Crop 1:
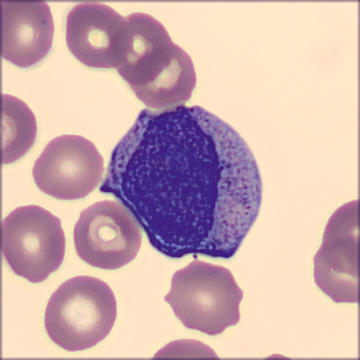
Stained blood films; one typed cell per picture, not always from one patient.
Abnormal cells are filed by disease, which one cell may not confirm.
Acute promyelocytic leukemia (AML-M3) cell.
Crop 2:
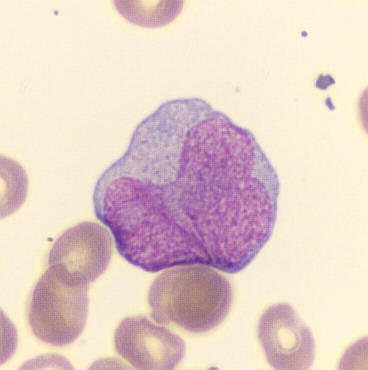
Acute promyelocytic leukemia (AML-M3) cell.
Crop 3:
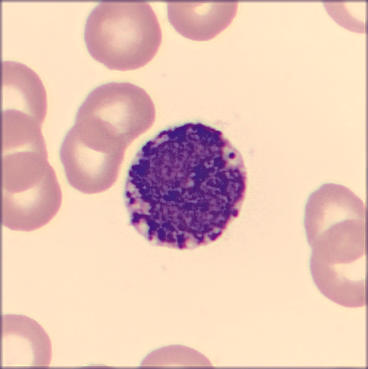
Basophil.
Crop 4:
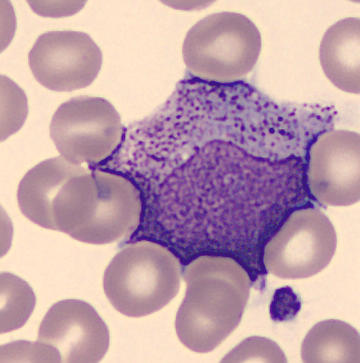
Promyelocyte.
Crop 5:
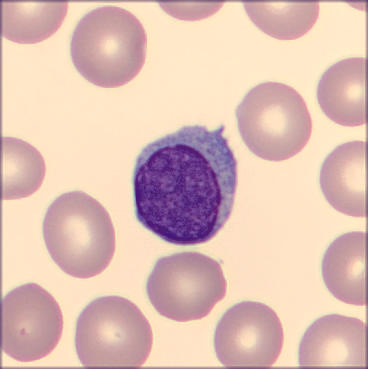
Lymphocyte.
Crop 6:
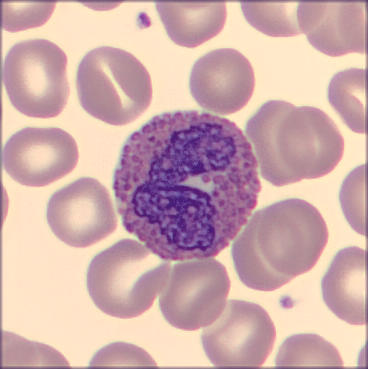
Eosinophil.